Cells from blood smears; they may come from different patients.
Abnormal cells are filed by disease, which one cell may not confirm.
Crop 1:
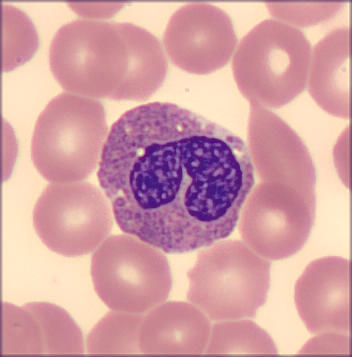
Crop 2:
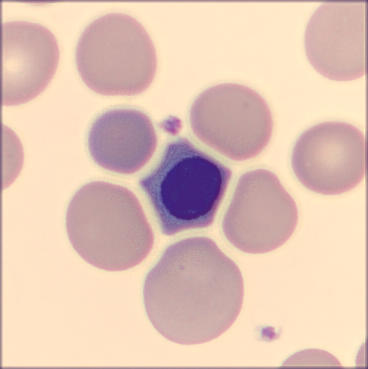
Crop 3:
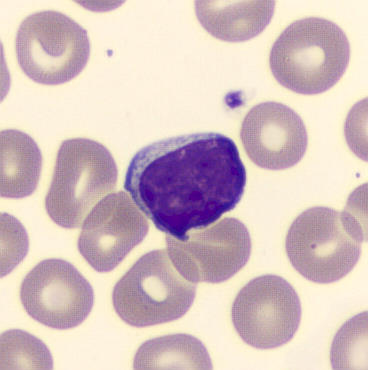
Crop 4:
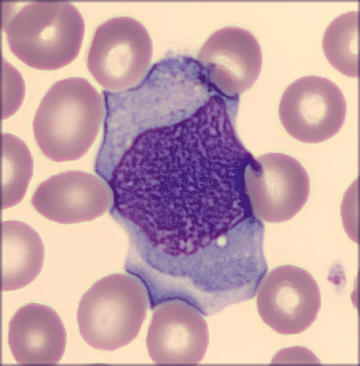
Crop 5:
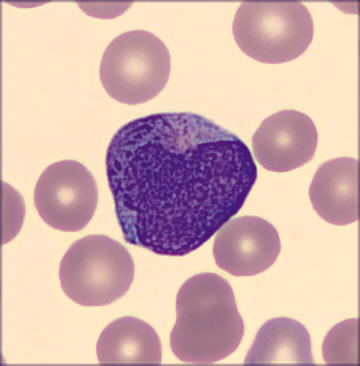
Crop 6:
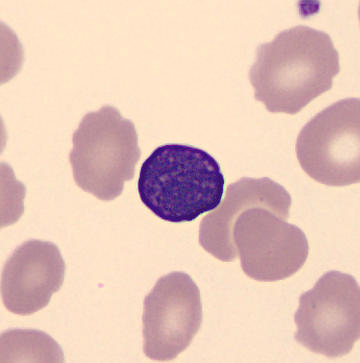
Crop 1: eosinophil
Crop 2: erythroblast
Crop 3: chronic lymphocytic leukemia cell
Crop 4: hyperbasophilic/activated lymphocyte
Crop 5: acute promyelocytic leukemia (AML-M3) cell
Crop 6: follicular lymphoma cell